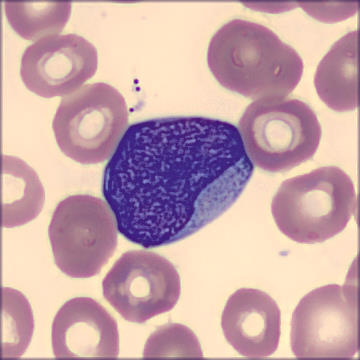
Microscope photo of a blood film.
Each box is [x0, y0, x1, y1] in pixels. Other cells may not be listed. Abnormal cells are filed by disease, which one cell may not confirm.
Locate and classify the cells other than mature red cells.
Myeloblast: [99, 112, 255, 251]